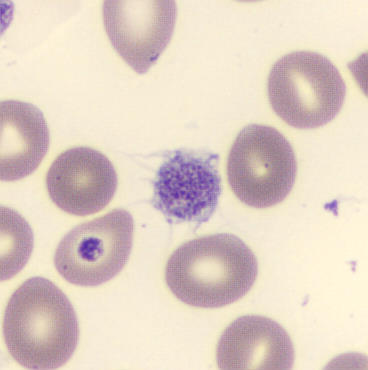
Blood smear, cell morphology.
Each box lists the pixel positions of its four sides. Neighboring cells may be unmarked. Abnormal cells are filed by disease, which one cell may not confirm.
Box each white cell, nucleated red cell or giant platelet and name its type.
Giant platelet: left=141, top=128, right=240, bottom=241